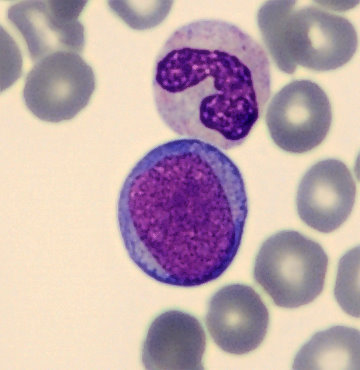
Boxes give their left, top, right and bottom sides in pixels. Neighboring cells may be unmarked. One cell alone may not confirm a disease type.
Stained blood film.
Undifferentiated blast: left=115, top=137, right=251, bottom=289
Neutrophil: left=148, top=16, right=271, bottom=151